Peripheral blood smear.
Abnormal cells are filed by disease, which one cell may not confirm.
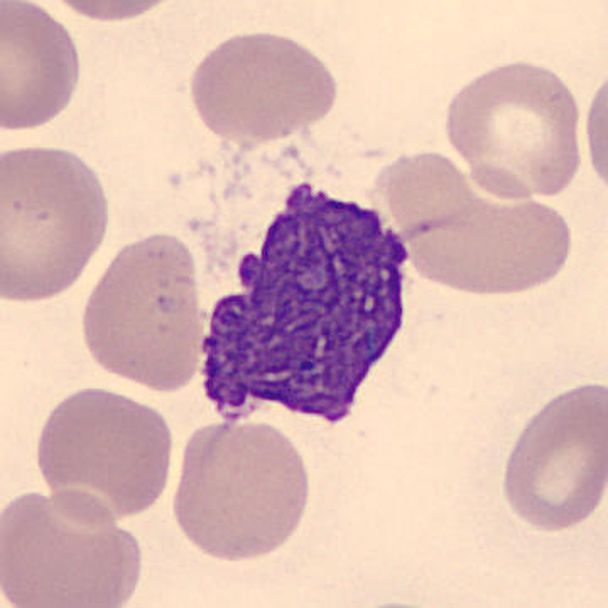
This is a lysed cell.